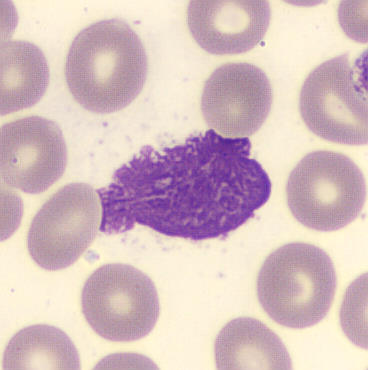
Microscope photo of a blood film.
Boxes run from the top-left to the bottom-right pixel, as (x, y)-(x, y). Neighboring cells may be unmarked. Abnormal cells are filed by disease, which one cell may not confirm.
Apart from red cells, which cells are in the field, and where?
Lysed cell: (96, 128)-(270, 249)